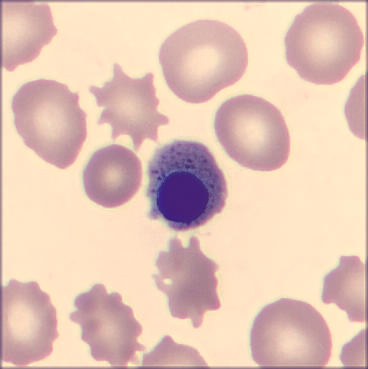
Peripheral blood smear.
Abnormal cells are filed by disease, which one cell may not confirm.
The cell is an erythroblast.